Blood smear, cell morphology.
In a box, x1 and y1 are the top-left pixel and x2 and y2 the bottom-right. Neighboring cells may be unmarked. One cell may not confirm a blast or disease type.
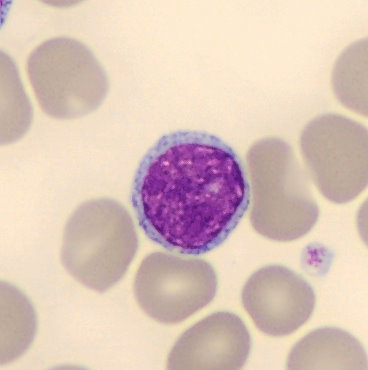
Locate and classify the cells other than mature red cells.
Chronic lymphocytic leukemia cell: x1=0 y1=0 x2=19 y2=46
Chronic lymphocytic leukemia cell: x1=128 y1=125 x2=250 y2=258